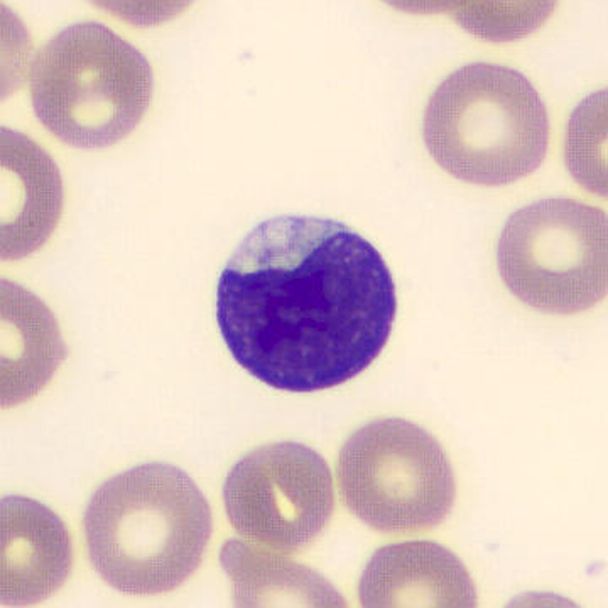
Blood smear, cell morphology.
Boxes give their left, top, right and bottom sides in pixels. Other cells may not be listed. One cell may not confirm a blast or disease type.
left=213, top=206, right=401, bottom=395: undifferentiated blast